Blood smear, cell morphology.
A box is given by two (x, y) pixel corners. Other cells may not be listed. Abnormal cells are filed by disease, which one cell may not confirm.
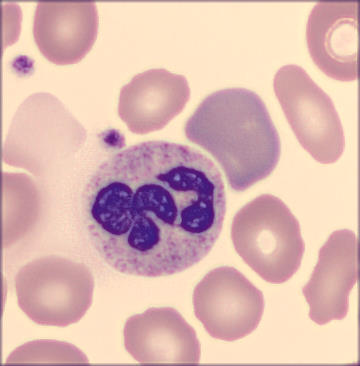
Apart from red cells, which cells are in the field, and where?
Neutrophil: (80, 138)-(227, 278)